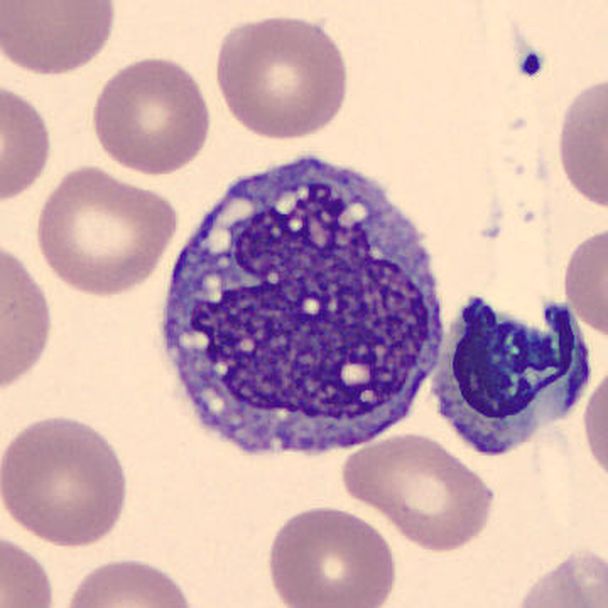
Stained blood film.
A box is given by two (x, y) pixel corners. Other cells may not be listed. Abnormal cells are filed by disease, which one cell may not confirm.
(159, 152)-(445, 460): monoblast